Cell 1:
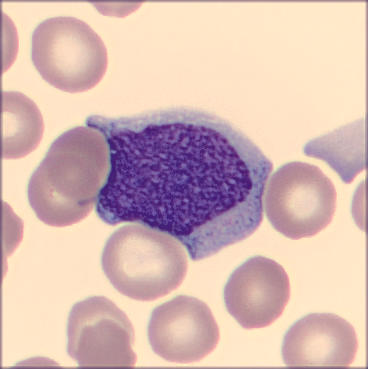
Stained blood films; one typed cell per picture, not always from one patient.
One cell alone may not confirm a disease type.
Myeloblast.
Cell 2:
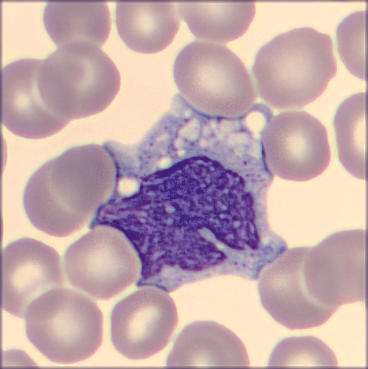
Monocyte.
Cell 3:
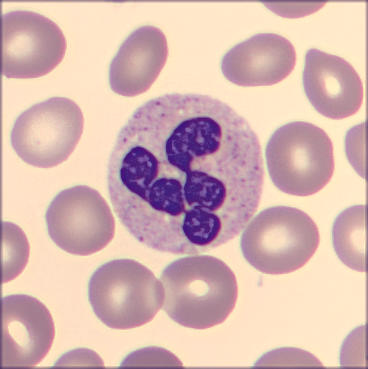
Neutrophil.
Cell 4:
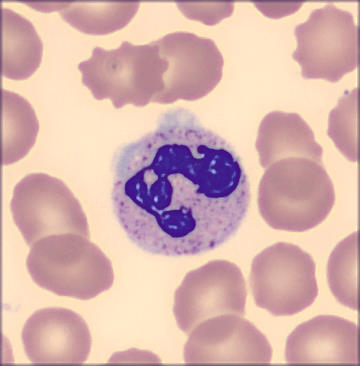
Neutrophil.